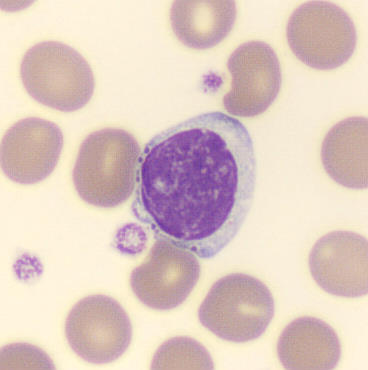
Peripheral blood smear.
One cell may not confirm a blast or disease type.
Cell type: large granular lymphocyte.